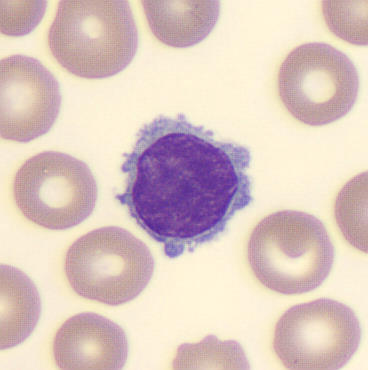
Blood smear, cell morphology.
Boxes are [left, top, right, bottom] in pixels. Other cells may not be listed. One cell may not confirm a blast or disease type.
[118, 110, 255, 258]: marginal zone lymphoma cell